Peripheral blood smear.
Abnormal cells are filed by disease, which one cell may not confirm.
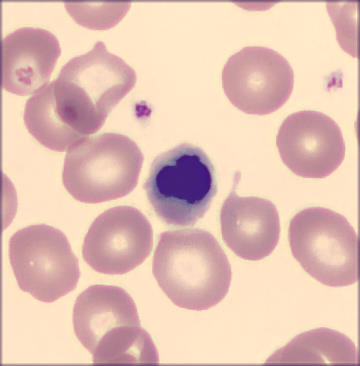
Erythroblast.